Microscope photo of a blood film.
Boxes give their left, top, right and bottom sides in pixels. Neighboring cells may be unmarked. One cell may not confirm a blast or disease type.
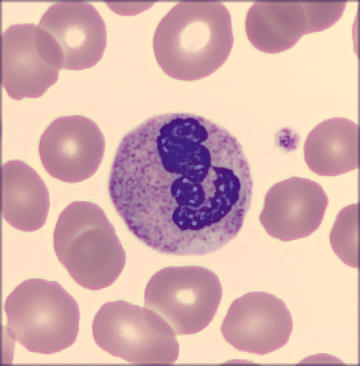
left=106, top=111, right=254, bottom=259: neutrophil